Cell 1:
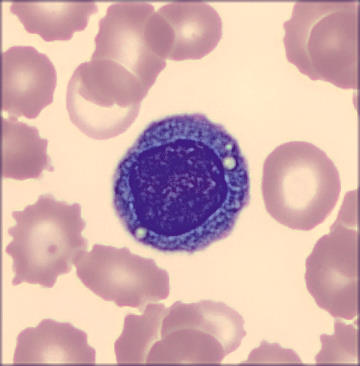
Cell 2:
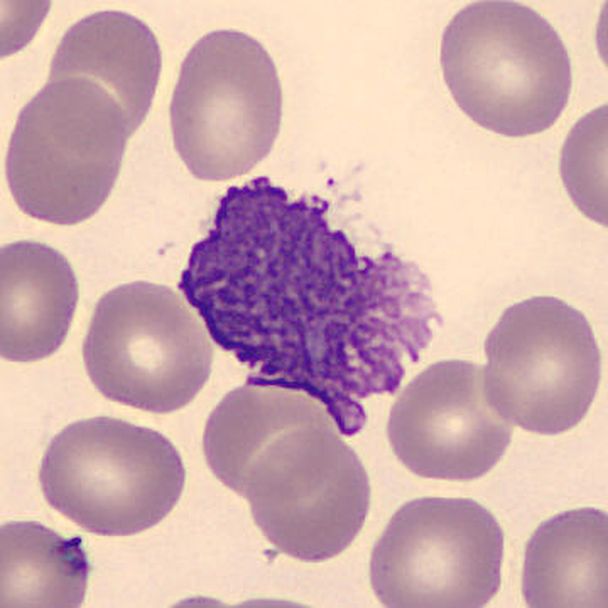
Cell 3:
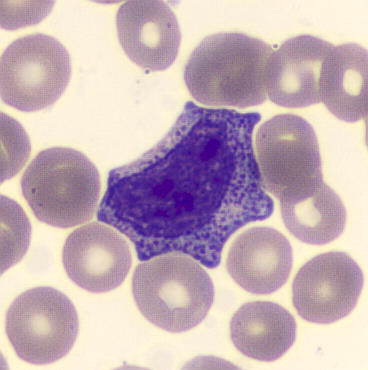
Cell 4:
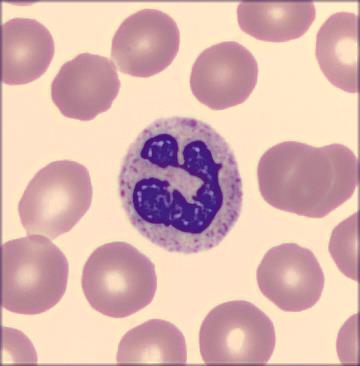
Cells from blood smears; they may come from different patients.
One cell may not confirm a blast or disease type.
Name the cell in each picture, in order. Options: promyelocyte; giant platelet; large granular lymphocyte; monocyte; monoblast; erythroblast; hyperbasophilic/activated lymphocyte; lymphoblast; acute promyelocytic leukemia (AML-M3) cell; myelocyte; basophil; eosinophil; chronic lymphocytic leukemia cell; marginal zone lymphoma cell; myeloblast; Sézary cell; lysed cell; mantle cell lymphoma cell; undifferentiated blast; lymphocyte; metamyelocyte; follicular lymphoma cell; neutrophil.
Cell 1: hyperbasophilic/activated lymphocyte
Cell 2: lysed cell
Cell 3: promyelocyte
Cell 4: neutrophil